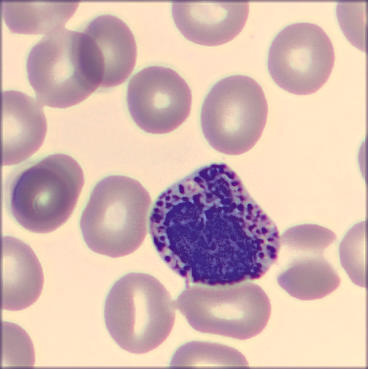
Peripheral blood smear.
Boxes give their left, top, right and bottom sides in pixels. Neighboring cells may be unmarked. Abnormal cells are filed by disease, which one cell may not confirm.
Basophil: left=146, top=159, right=280, bottom=289